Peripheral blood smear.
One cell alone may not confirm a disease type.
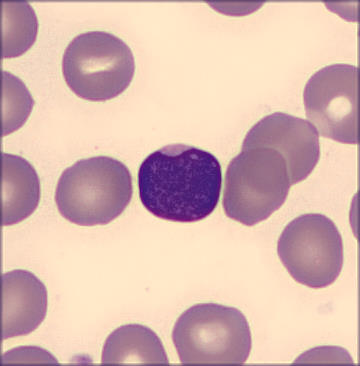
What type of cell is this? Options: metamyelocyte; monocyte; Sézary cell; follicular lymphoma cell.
The cell is a follicular lymphoma cell.